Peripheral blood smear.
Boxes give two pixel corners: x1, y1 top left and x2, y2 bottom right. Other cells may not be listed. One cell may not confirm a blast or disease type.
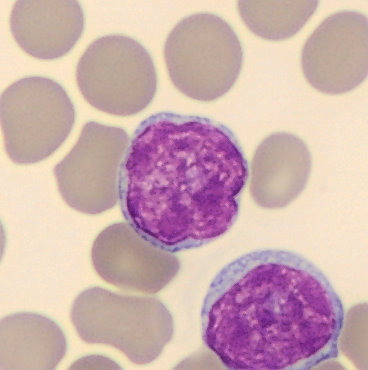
x1=116 y1=106 x2=249 y2=254: chronic lymphocytic leukemia cell
x1=198 y1=244 x2=344 y2=370: chronic lymphocytic leukemia cell